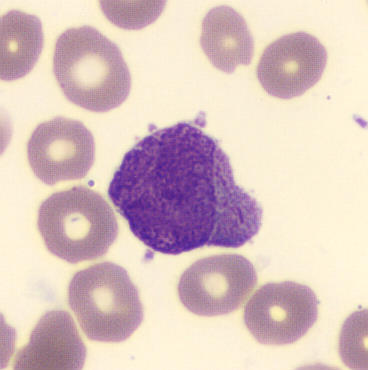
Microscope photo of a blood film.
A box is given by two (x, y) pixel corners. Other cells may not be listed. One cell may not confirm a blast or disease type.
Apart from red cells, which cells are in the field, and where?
Acute promyelocytic leukemia (AML-M3) cell: (106, 117)-(261, 258)